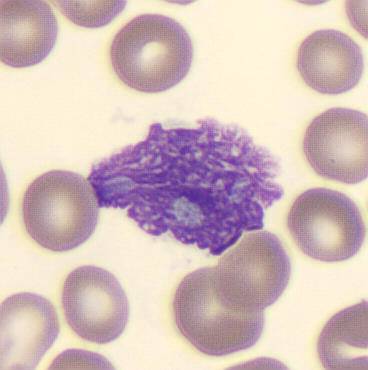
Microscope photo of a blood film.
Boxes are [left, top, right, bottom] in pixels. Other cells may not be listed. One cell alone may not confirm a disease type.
Lysed cell: [85, 114, 286, 260]